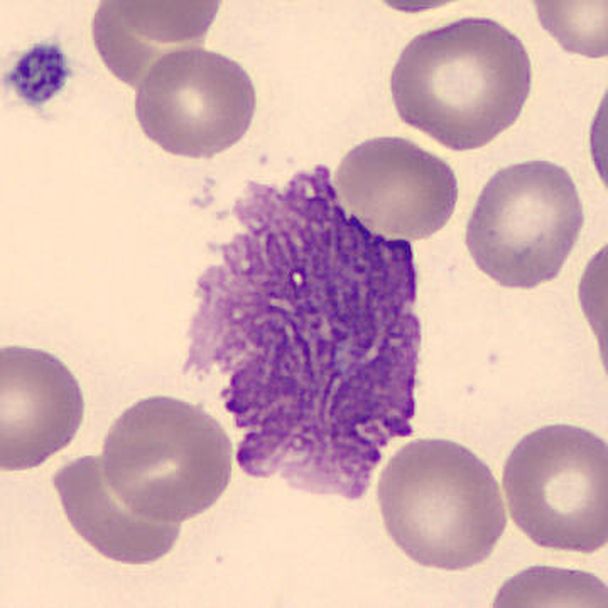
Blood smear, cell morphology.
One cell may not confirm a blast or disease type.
Lysed cell.